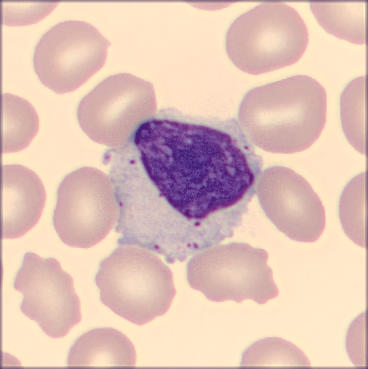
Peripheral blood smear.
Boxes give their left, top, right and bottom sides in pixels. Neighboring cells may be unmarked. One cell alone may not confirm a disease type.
Large granular lymphocyte: left=102, top=107, right=258, bottom=265